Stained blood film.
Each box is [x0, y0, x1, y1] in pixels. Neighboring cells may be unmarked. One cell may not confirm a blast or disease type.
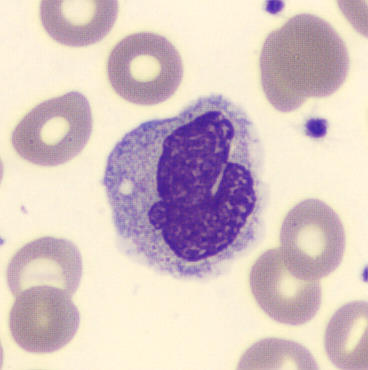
[99, 91, 269, 282]: monocyte